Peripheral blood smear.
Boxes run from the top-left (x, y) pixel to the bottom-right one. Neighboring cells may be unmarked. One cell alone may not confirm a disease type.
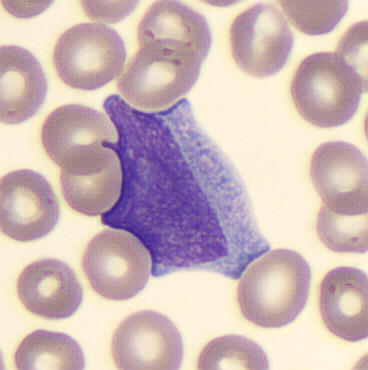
Myeloblast: (93, 84) to (270, 286)